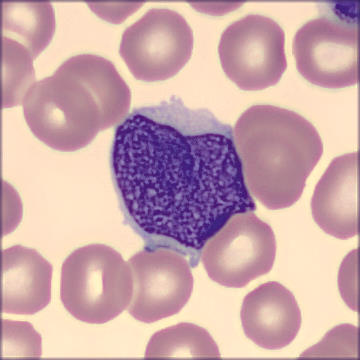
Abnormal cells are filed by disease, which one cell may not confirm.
Peripheral blood smear.
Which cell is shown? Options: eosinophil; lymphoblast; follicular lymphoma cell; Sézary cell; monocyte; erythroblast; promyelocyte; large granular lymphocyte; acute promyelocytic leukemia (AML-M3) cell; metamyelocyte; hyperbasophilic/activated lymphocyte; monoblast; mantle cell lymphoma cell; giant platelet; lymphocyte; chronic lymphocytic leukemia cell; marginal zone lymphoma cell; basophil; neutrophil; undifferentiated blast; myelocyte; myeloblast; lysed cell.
This is a myeloblast.